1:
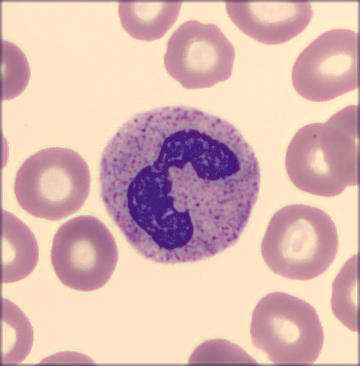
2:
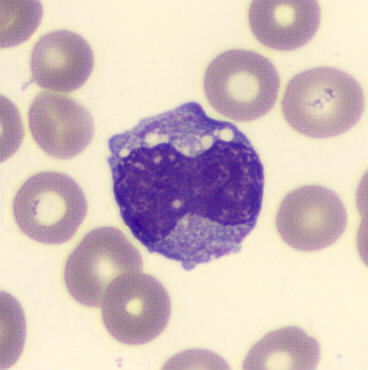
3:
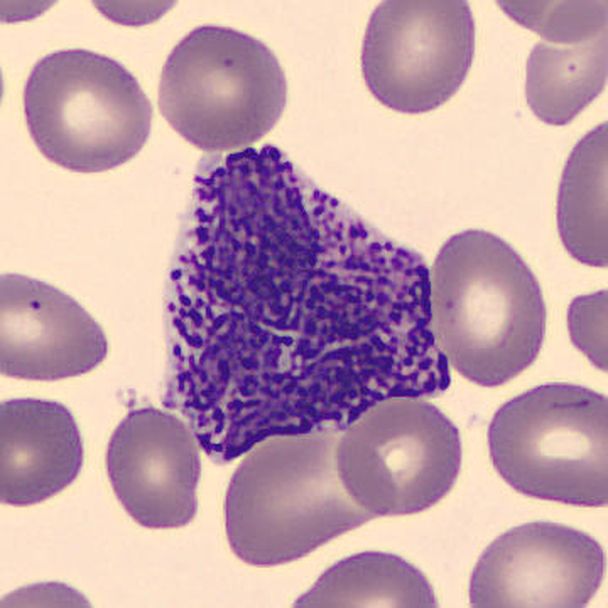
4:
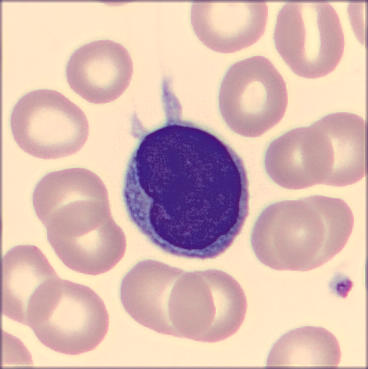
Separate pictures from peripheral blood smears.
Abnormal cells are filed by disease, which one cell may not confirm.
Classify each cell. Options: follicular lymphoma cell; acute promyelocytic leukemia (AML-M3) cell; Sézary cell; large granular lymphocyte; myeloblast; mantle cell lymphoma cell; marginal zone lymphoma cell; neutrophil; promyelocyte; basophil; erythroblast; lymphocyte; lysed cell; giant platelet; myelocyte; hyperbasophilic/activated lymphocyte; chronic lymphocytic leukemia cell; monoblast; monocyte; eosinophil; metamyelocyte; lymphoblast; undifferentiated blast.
1: neutrophil
2: monocyte
3: basophil
4: Sézary cell